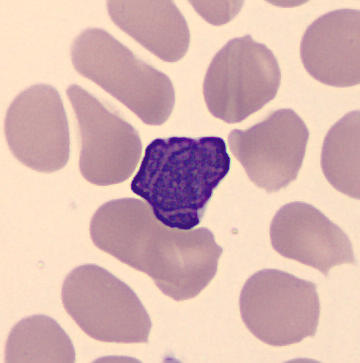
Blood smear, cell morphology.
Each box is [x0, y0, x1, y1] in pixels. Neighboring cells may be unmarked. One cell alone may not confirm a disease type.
Follicular lymphoma cell: [130, 132, 230, 228]